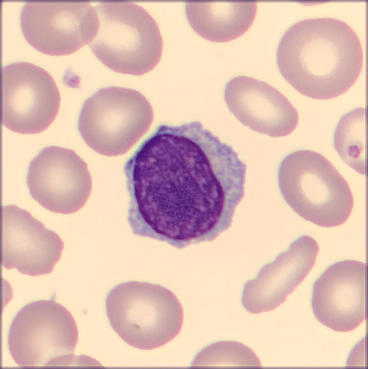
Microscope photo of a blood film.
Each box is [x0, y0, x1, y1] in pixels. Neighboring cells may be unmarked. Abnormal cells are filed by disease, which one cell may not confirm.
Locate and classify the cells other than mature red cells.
Lymphocyte: [123, 120, 246, 248]